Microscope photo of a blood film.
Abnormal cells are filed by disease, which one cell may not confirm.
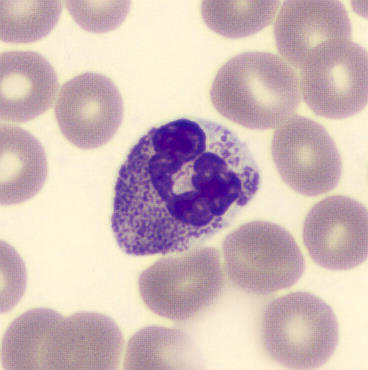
Neutrophil.